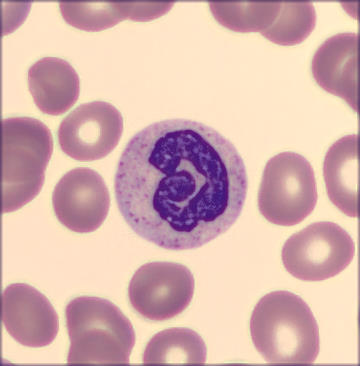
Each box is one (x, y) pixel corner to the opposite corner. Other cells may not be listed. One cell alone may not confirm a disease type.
Peripheral blood smear.
Neutrophil: (111, 116) to (249, 254)